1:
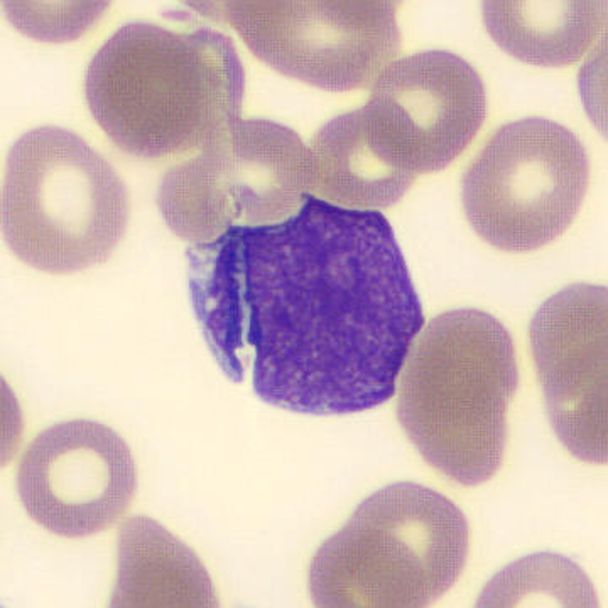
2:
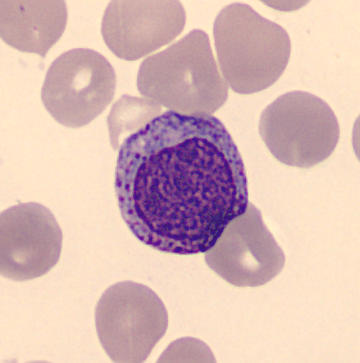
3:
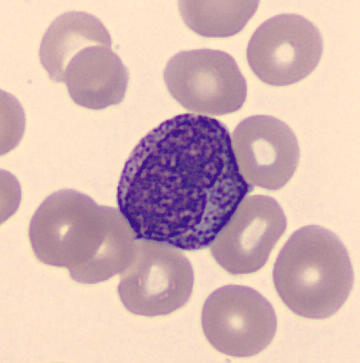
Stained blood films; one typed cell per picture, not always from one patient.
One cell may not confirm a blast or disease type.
1: myeloblast
2: myelocyte
3: myelocyte